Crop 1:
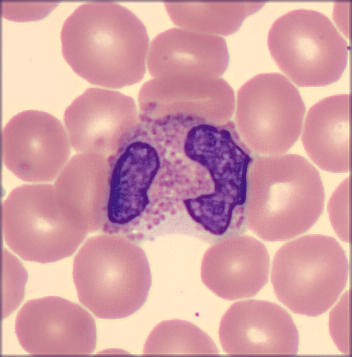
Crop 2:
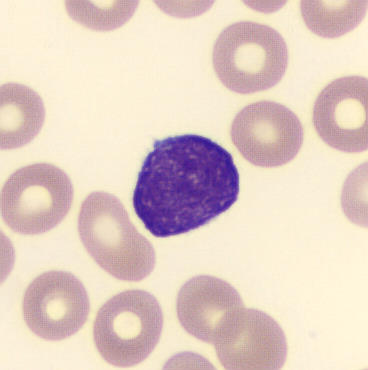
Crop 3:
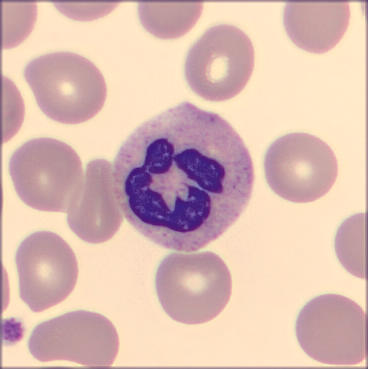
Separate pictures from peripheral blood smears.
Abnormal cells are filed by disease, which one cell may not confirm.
Crop 1: eosinophil
Crop 2: mantle cell lymphoma cell
Crop 3: neutrophil